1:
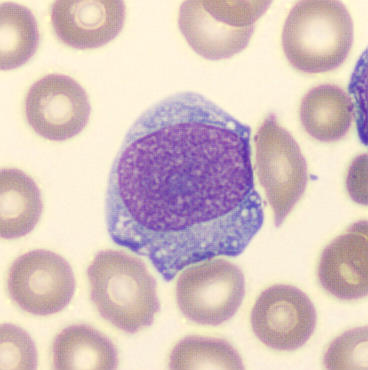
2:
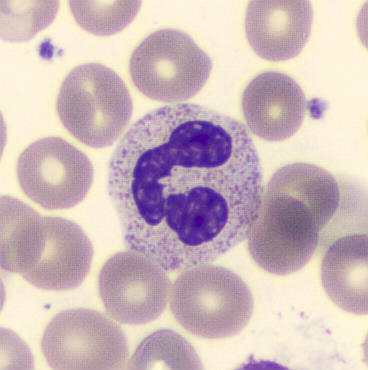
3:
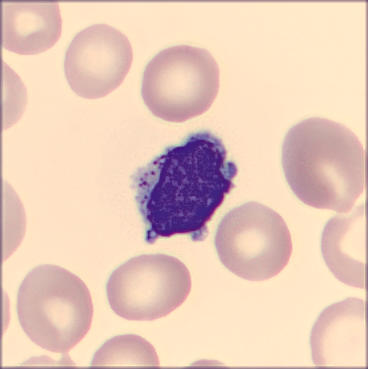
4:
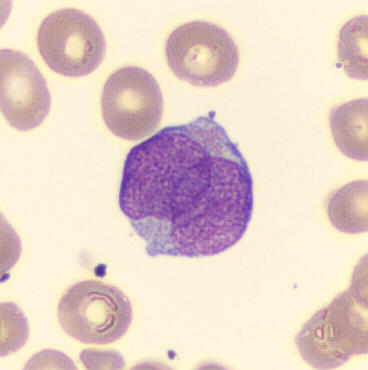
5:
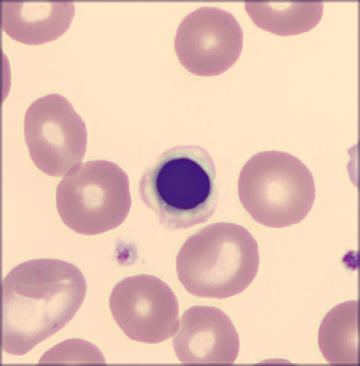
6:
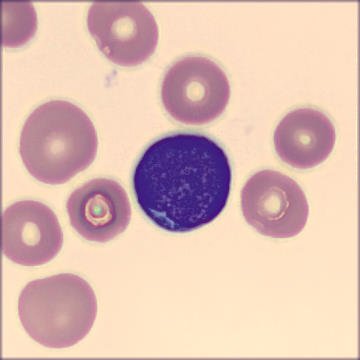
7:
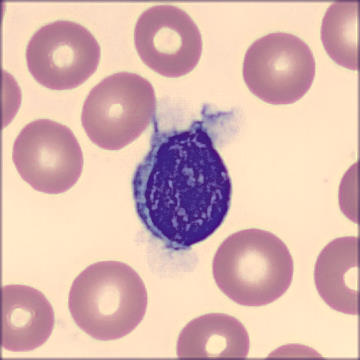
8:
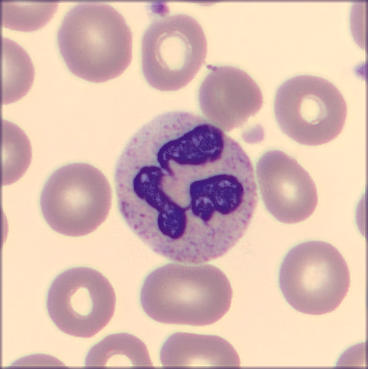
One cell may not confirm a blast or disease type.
Separate pictures from peripheral blood smears.
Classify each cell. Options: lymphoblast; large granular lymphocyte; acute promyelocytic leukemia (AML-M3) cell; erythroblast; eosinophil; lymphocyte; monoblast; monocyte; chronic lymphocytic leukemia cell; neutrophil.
1: monoblast
2: neutrophil
3: large granular lymphocyte
4: acute promyelocytic leukemia (AML-M3) cell
5: erythroblast
6: lymphoblast
7: chronic lymphocytic leukemia cell
8: neutrophil